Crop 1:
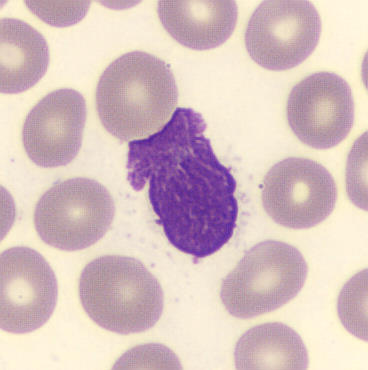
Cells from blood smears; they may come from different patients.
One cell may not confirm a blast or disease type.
Lysed cell.
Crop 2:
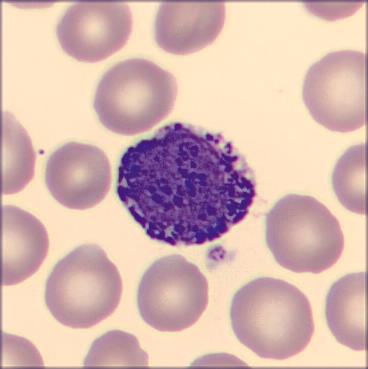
Basophil.